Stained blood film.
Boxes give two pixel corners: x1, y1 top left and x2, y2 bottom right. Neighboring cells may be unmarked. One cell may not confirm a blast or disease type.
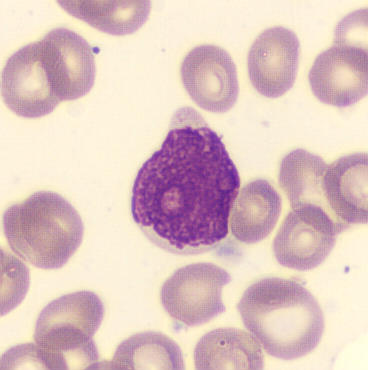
Lymphoblast: x1=127 y1=106 x2=244 y2=258